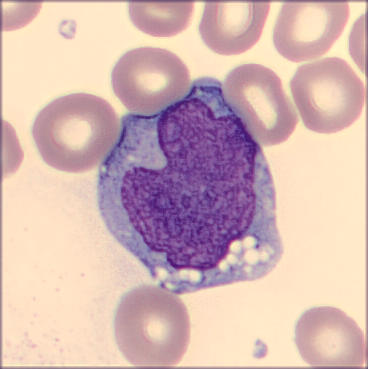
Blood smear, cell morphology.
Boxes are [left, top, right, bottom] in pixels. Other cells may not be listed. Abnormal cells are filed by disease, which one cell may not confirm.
Monoblast: [96, 77, 277, 294]